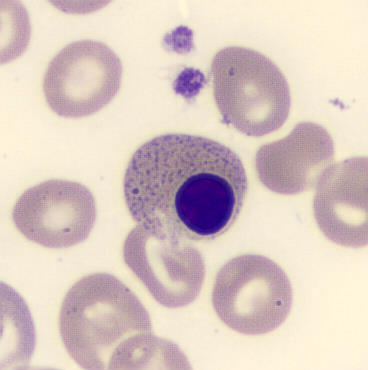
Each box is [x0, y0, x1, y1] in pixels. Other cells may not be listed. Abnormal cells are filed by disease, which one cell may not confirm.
Peripheral blood smear.
Erythroblast: [122, 132, 249, 241]